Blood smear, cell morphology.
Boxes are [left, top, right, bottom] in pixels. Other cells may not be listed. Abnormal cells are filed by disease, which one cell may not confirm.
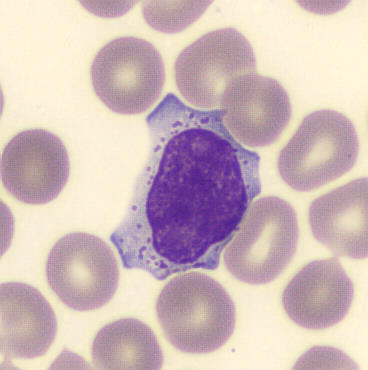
[110, 93, 261, 282]: large granular lymphocyte